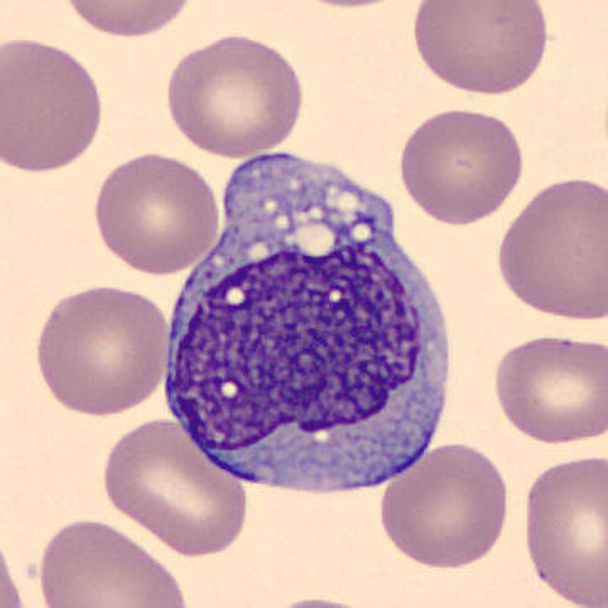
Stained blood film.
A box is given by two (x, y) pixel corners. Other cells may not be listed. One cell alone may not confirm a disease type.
Monocyte: (160, 144)-(450, 497)